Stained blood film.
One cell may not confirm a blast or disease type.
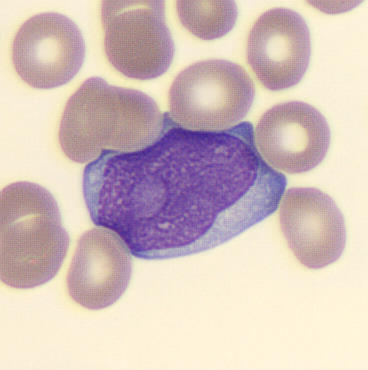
Cell type: undifferentiated blast.